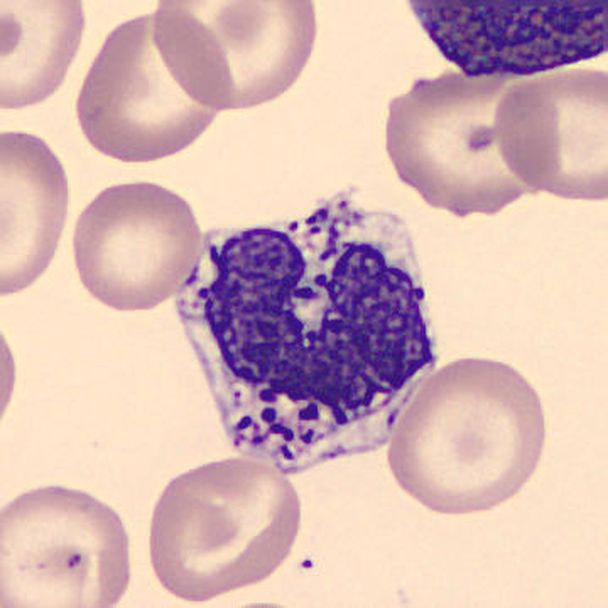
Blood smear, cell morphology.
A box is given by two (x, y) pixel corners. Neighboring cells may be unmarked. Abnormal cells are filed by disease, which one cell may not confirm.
Basophil: (173, 193)-(438, 477)